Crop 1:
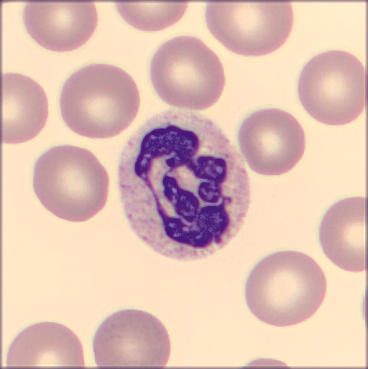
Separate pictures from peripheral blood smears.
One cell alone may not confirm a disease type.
Neutrophil.
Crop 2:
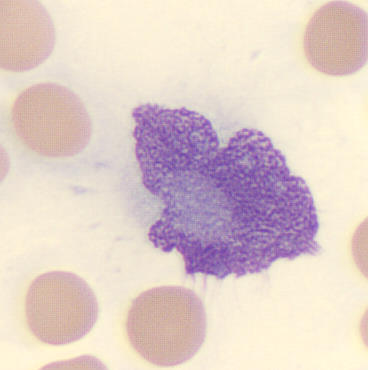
Lysed cell.
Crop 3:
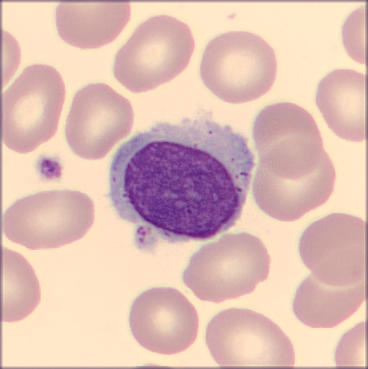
Large granular lymphocyte.
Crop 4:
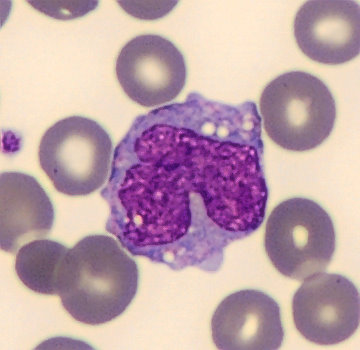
Monocyte.